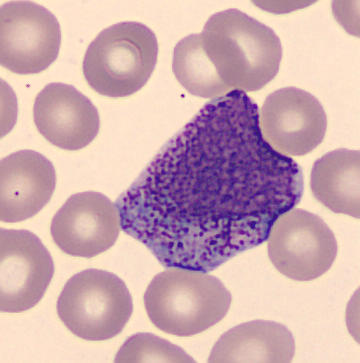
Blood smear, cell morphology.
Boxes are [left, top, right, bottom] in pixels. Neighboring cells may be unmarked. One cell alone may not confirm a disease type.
[116, 87, 301, 275]: promyelocyte